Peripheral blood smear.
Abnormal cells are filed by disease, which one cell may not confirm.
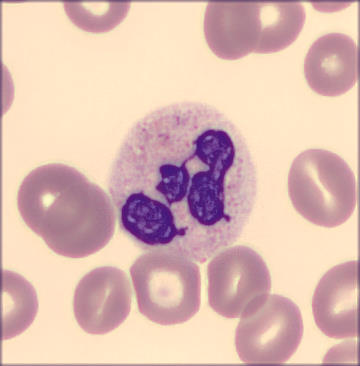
The cell is a neutrophil.